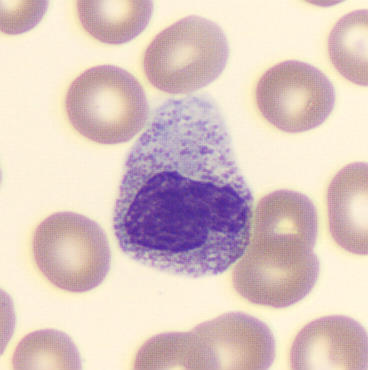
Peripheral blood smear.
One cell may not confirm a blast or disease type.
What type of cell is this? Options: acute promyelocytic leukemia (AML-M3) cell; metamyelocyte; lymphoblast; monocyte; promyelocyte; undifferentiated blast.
This is a metamyelocyte.